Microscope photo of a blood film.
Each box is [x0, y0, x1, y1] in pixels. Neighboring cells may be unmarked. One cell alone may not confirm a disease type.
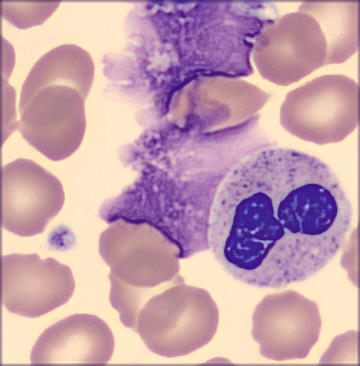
[65, 4, 259, 234]: undifferentiated blast